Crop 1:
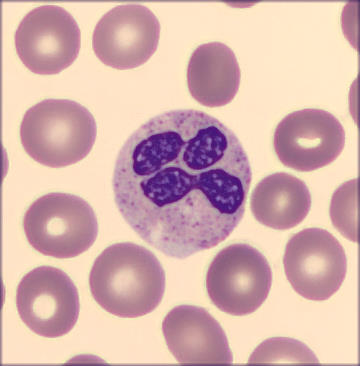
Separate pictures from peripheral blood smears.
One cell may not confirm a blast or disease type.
Neutrophil.
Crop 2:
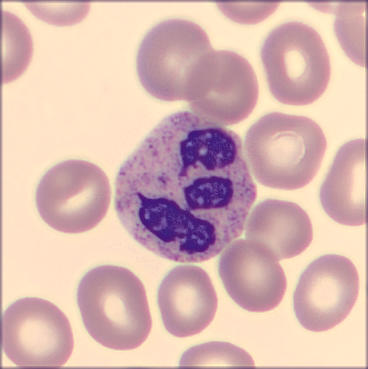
Neutrophil.